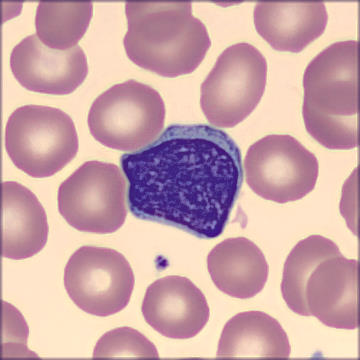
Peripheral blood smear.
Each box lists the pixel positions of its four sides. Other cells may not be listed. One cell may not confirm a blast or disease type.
left=121, top=121, right=245, bottom=240: chronic lymphocytic leukemia cell